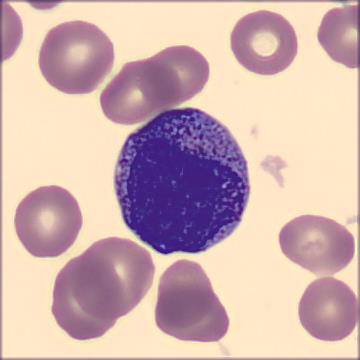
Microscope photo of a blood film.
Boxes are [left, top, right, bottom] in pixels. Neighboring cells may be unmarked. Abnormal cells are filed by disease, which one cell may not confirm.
Acute promyelocytic leukemia (AML-M3) cell: [112, 106, 253, 256]